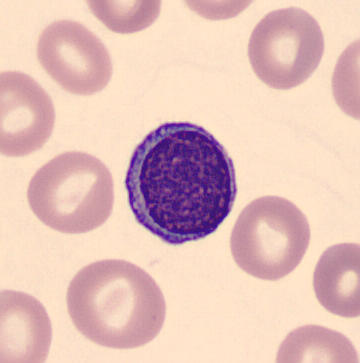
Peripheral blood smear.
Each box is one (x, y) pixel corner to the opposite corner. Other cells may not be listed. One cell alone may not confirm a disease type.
(124, 120) to (238, 244): marginal zone lymphoma cell